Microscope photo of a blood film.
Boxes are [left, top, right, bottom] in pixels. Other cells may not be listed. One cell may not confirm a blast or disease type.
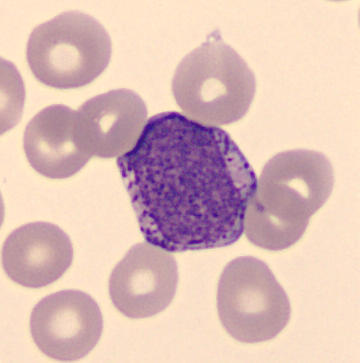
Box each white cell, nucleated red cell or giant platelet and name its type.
Myelocyte: [116, 109, 256, 255]